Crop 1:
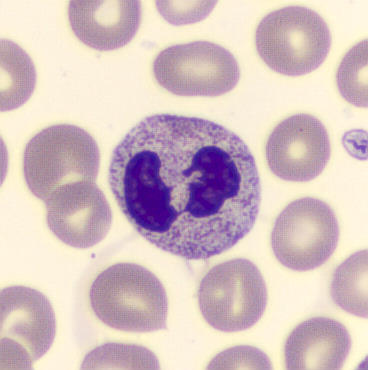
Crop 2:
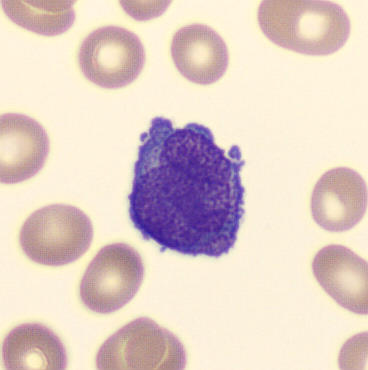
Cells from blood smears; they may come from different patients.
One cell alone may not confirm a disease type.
Crop 1: neutrophil
Crop 2: acute promyelocytic leukemia (AML-M3) cell